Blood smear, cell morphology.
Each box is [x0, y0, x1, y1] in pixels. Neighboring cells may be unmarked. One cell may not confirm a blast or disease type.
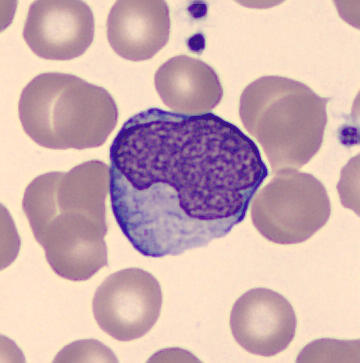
Hyperbasophilic/activated lymphocyte: [107, 103, 267, 258]